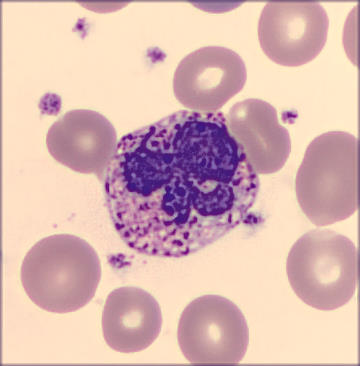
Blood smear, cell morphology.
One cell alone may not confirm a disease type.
This is a basophil.